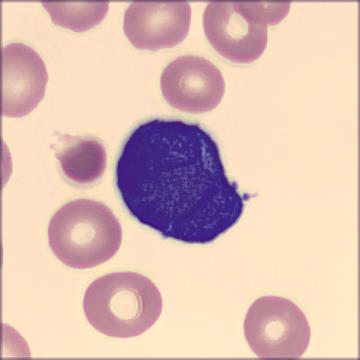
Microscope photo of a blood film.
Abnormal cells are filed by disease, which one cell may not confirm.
This is an acute promyelocytic leukemia (AML-M3) cell.